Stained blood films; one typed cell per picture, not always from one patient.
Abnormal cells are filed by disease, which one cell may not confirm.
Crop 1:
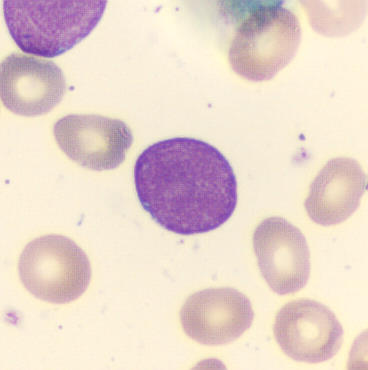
Lymphoblast.
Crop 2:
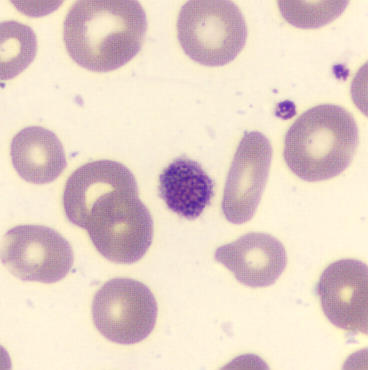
Giant platelet.